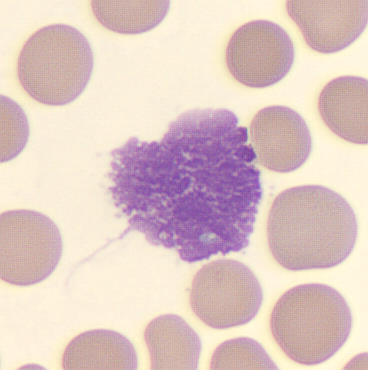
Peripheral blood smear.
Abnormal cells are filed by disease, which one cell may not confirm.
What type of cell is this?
The cell is a lysed cell.